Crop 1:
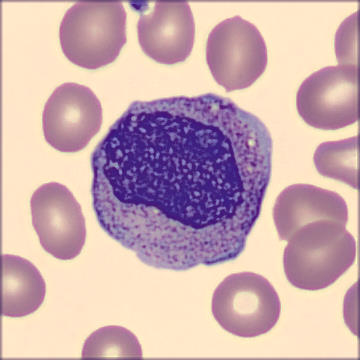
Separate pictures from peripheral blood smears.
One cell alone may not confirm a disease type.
Acute promyelocytic leukemia (AML-M3) cell.
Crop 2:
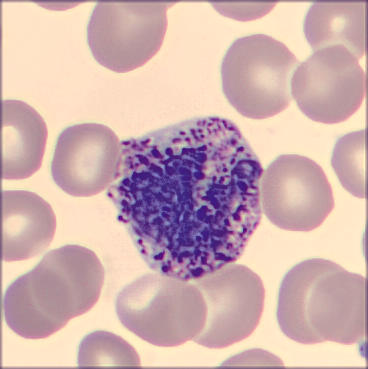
Basophil.
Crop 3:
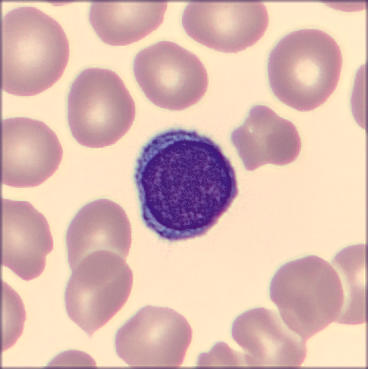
Lymphocyte.
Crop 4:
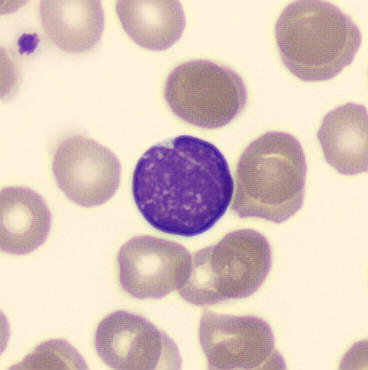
Lymphoblast.